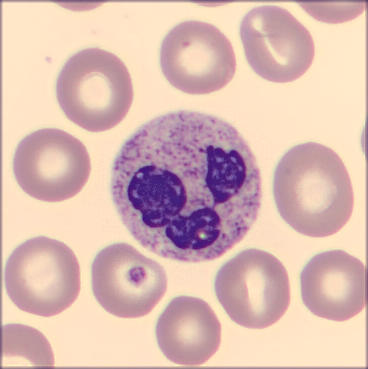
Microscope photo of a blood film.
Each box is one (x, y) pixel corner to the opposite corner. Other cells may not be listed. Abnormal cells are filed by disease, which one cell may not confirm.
(108, 109) to (263, 264): neutrophil